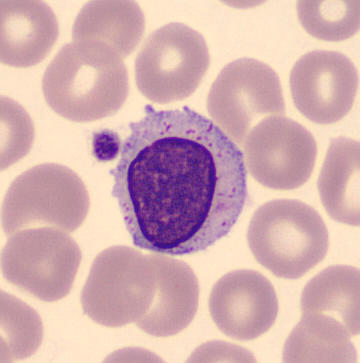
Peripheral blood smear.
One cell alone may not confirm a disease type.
Large granular lymphocyte.